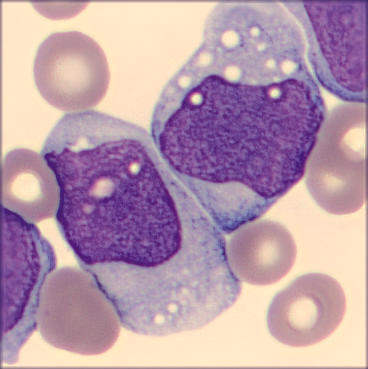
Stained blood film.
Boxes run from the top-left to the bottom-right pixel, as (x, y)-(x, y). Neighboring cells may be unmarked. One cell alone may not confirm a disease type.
3 cells are marked: monoblast (3).
(42, 105)-(233, 337): monoblast
(149, 8)-(325, 230): monoblast
(301, 0)-(364, 104): monoblast